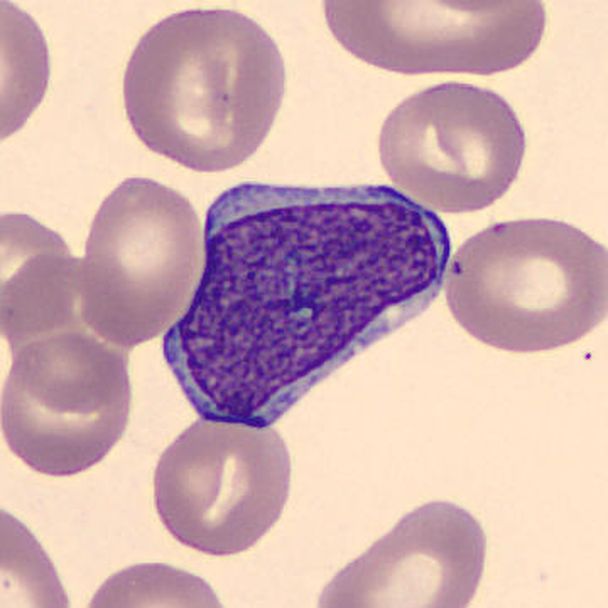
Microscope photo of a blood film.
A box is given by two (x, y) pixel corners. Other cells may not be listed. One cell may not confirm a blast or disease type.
Myeloblast: (161, 174)-(454, 429)